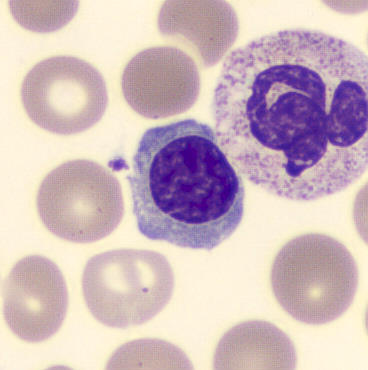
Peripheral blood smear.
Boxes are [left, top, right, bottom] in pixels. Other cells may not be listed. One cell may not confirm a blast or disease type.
Erythroblast: [128, 116, 245, 251]
Neutrophil: [208, 26, 368, 204]